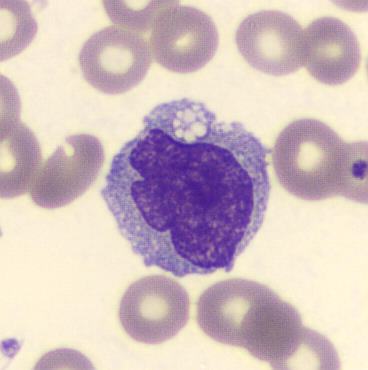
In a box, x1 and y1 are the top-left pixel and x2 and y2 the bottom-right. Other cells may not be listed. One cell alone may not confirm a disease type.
Blood smear, cell morphology.
Monocyte: x1=98 y1=97 x2=275 y2=279